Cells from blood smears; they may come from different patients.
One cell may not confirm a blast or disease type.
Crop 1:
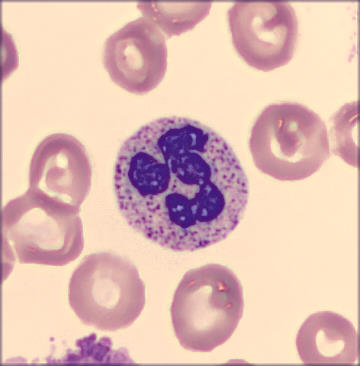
Neutrophil.
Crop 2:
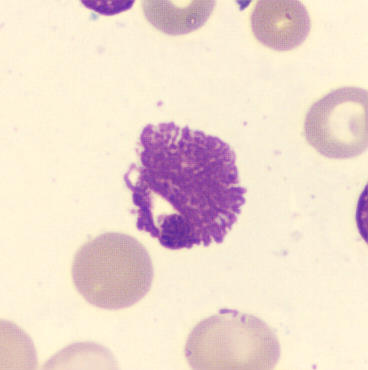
Lysed cell.